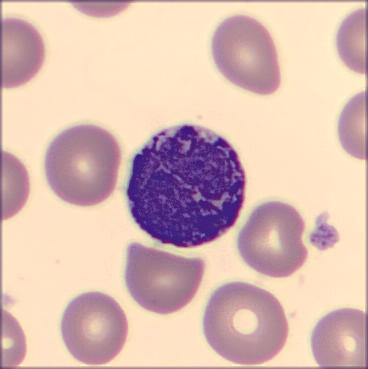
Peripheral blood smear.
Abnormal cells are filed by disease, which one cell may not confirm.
This is a basophil.